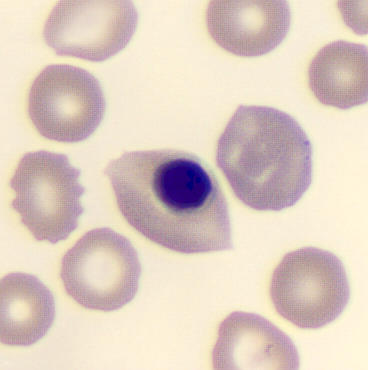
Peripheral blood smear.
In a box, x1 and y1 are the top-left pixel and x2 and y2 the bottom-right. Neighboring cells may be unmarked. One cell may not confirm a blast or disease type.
x1=105 y1=143 x2=233 y2=253: erythroblast